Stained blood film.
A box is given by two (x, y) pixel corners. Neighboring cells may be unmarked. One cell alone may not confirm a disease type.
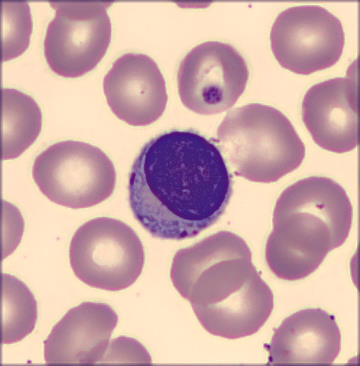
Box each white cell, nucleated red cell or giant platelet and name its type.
Large granular lymphocyte: (126, 127)-(231, 240)